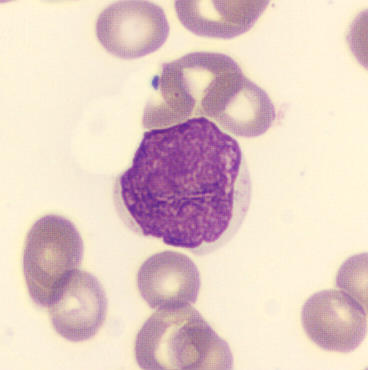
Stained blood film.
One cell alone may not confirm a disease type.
This is a lymphoblast.